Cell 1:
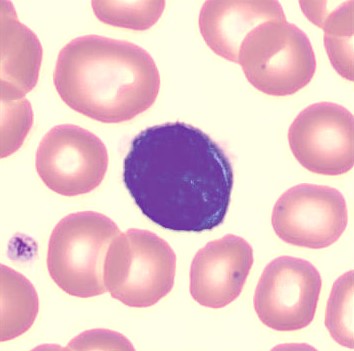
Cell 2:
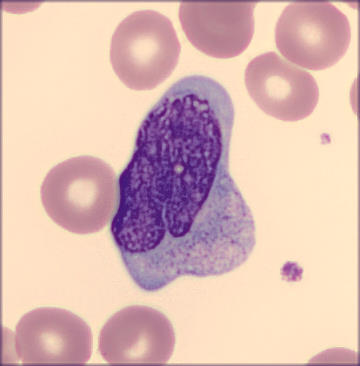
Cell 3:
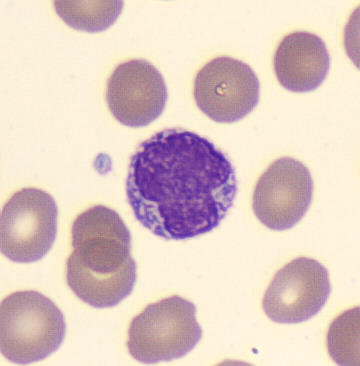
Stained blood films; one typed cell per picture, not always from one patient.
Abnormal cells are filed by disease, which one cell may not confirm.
Cell 1: Sézary cell
Cell 2: monocyte
Cell 3: lymphocyte